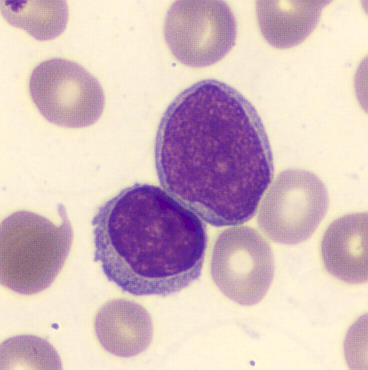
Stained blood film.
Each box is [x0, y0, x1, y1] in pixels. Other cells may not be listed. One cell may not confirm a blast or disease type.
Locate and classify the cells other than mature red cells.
Lymphocyte: [87, 190, 196, 294]
Myeloblast: [153, 78, 276, 227]